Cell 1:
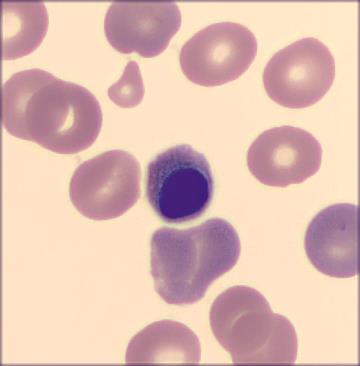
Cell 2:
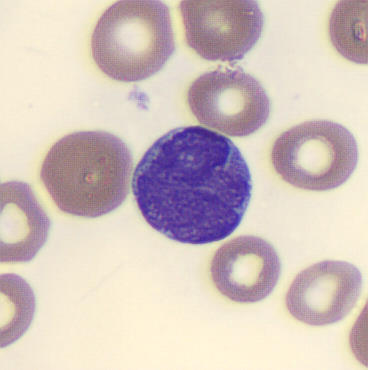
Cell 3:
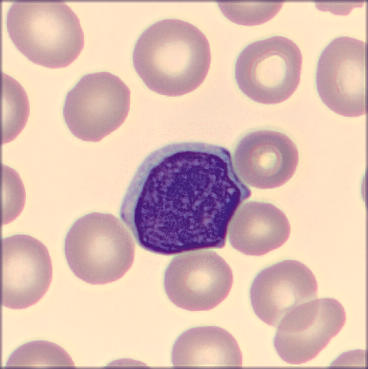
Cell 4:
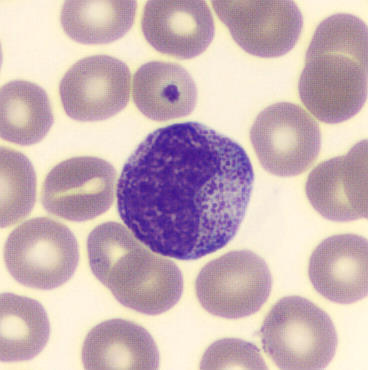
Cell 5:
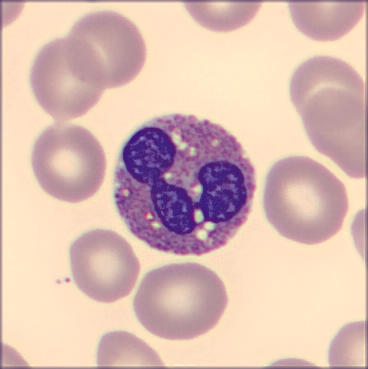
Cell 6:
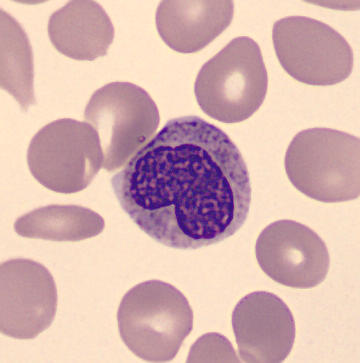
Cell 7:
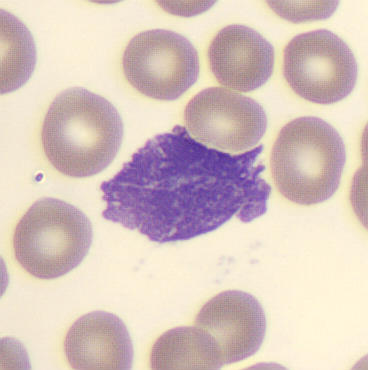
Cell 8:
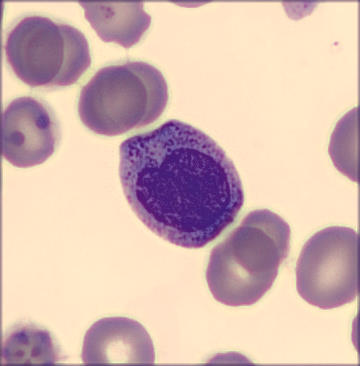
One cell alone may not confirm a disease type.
Cells from blood smears; they may come from different patients.
Cell 1: erythroblast
Cell 2: myeloblast
Cell 3: chronic lymphocytic leukemia cell
Cell 4: myelocyte
Cell 5: eosinophil
Cell 6: metamyelocyte
Cell 7: lysed cell
Cell 8: myelocyte